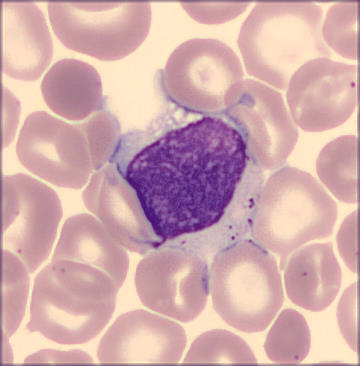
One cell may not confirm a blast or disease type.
Microscope photo of a blood film.
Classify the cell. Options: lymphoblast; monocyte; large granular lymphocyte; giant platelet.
Large granular lymphocyte.